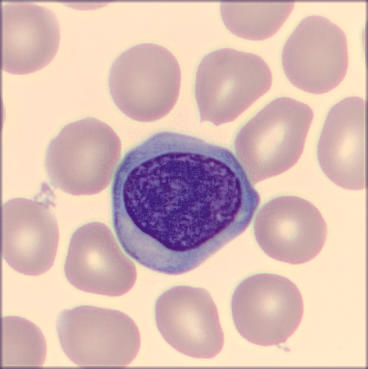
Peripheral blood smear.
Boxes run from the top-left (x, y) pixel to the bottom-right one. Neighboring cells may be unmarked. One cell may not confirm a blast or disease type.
Hyperbasophilic/activated lymphocyte: (109, 129) to (257, 278)